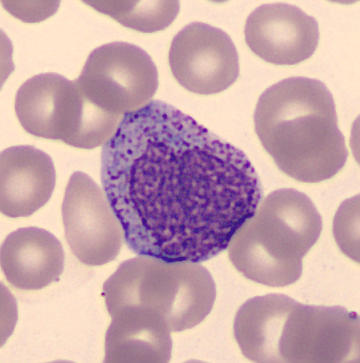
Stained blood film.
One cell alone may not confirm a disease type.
Promyelocyte.